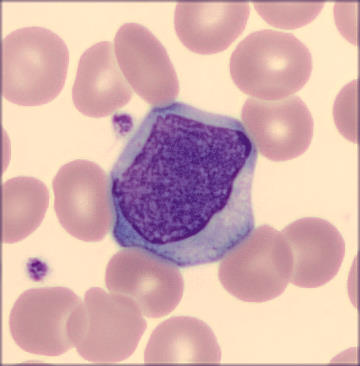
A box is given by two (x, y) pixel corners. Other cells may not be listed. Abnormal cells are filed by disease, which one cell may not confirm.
Blood smear, cell morphology.
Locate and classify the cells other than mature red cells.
Hyperbasophilic/activated lymphocyte: (107, 101)-(257, 267)